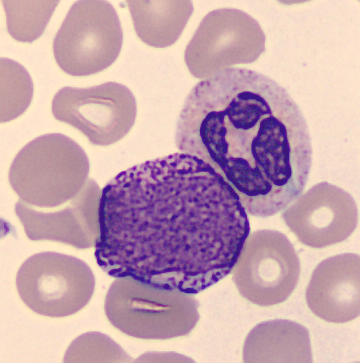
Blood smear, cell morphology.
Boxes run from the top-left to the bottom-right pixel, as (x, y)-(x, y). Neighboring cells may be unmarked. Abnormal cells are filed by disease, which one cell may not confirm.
(92, 153)-(249, 294): myelocyte